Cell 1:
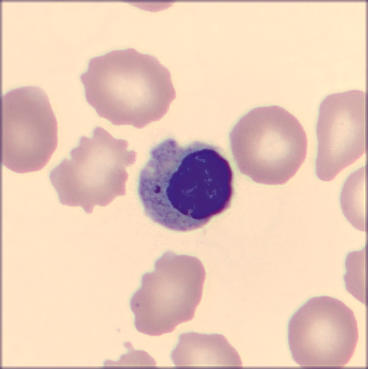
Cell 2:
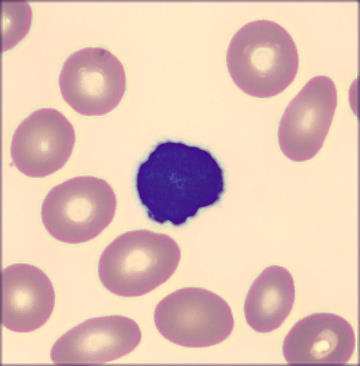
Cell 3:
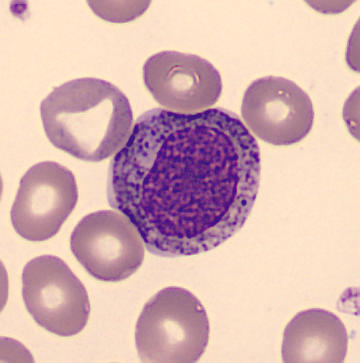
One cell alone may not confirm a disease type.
Stained blood films; one typed cell per picture, not always from one patient.
Cell 1: erythroblast
Cell 2: lymphocyte
Cell 3: myelocyte